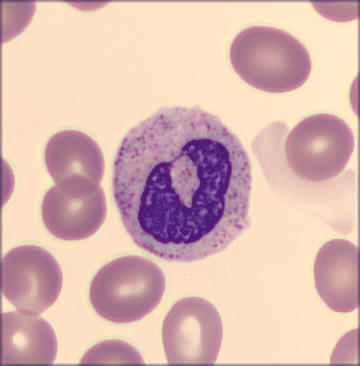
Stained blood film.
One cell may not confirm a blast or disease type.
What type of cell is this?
Neutrophil.